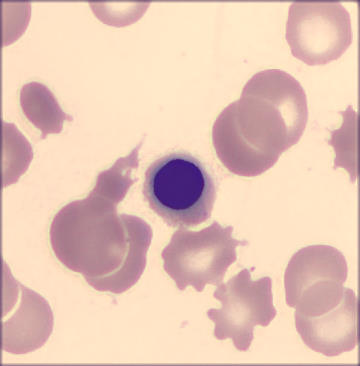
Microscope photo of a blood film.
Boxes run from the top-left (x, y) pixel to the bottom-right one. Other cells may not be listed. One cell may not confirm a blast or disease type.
(142, 151) to (218, 228): erythroblast